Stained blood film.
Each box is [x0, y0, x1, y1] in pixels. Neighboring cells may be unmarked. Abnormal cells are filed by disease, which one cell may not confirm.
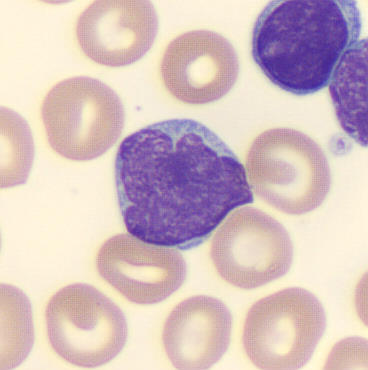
Lymphoblast: [111, 113, 251, 253]
Lymphoblast: [246, 0, 359, 95]